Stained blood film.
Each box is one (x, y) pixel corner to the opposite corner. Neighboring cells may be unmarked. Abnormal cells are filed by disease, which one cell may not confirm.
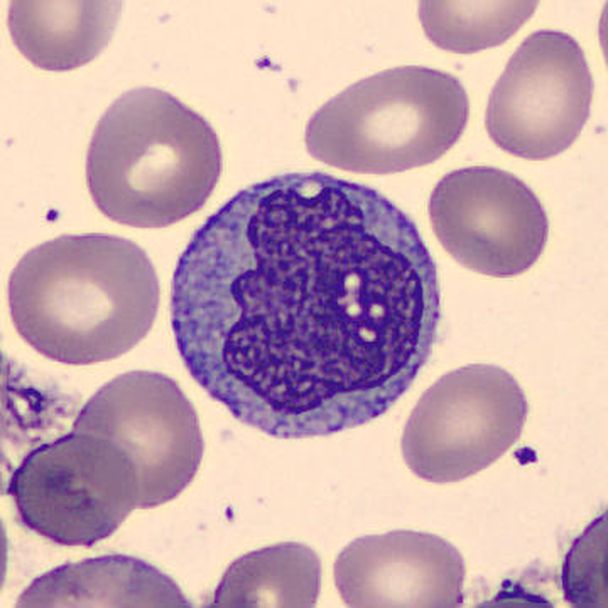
Monocyte: (166, 168) to (446, 443)